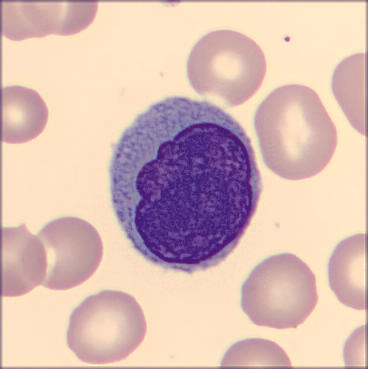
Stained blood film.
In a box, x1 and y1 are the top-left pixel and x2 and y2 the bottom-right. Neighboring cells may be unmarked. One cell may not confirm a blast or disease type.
x1=106 y1=97 x2=262 y2=275: Sézary cell